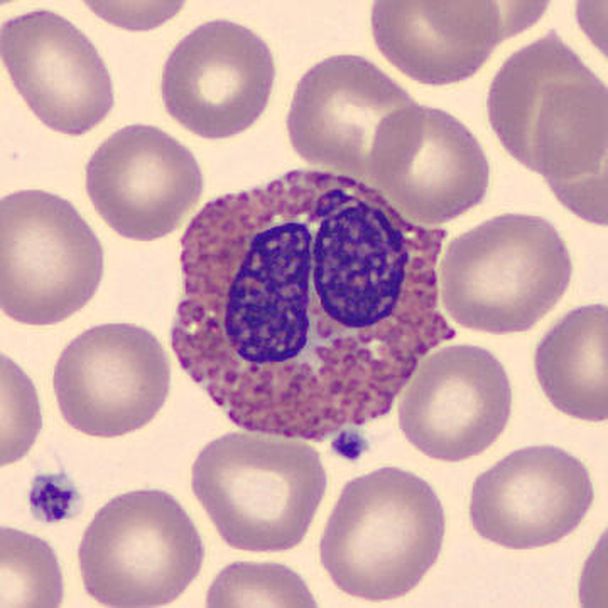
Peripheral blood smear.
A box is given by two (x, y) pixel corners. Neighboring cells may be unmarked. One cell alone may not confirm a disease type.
Eosinophil: (166, 164)-(453, 445)